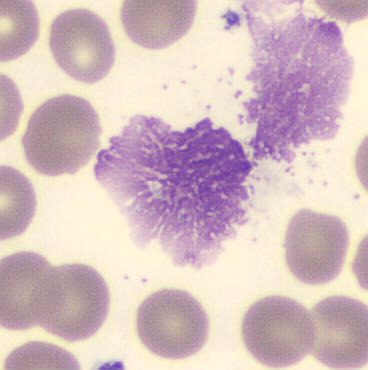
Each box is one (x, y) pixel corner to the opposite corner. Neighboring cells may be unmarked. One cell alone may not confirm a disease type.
Microscope photo of a blood film.
(89, 92) to (263, 261): lysed cell
(222, 14) to (368, 246): lysed cell